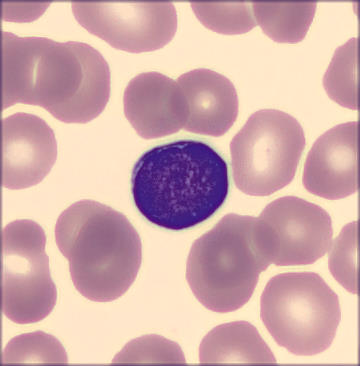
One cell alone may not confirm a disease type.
Peripheral blood smear.
Classified as a follicular lymphoma cell.